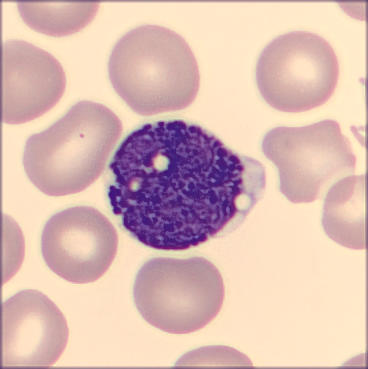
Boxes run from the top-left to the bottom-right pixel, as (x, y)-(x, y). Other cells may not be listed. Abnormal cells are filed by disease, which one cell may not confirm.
Microscope photo of a blood film.
Basophil: (104, 116)-(250, 253)